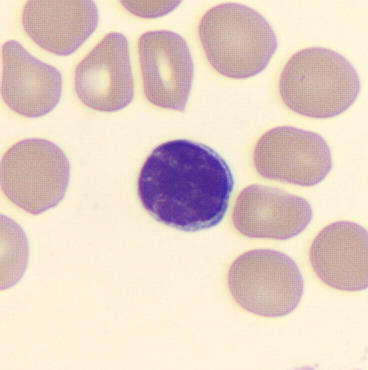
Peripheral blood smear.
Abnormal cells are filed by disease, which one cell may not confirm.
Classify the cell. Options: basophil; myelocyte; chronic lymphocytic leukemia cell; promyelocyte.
Chronic lymphocytic leukemia cell.